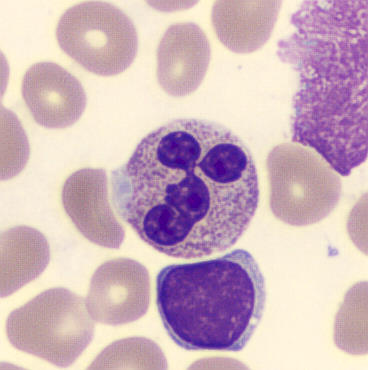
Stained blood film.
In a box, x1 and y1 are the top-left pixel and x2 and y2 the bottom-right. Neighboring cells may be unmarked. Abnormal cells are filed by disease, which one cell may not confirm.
Neutrophil: x1=124 y1=120 x2=250 y2=253